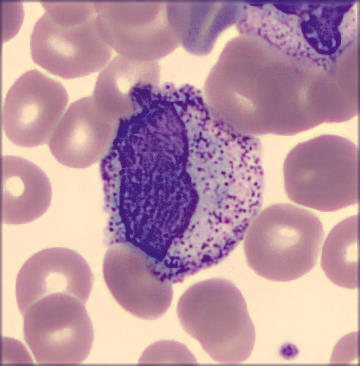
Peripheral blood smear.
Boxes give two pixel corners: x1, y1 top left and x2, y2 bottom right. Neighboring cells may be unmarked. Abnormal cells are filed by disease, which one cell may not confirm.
x1=96 y1=78 x2=265 y2=283: metamyelocyte
x1=230 y1=1 x2=359 y2=90: metamyelocyte